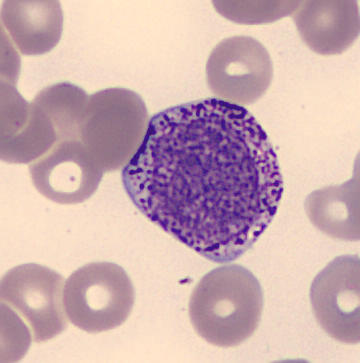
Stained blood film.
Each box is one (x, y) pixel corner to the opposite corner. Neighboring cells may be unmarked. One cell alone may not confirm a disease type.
Myelocyte: (120, 97) to (284, 264)